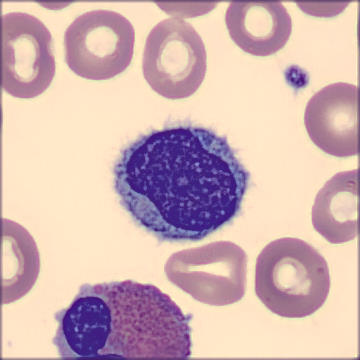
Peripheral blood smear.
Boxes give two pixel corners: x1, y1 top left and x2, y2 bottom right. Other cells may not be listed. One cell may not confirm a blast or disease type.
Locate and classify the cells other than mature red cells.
Eosinophil: x1=45 y1=279 x2=185 y2=350
Mantle cell lymphoma cell: x1=111 y1=118 x2=252 y2=245